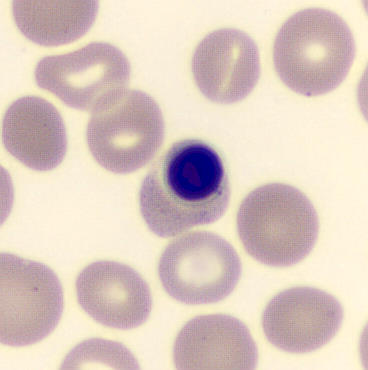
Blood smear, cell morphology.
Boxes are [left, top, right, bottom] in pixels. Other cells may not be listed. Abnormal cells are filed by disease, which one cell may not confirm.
Erythroblast: [137, 135, 232, 237]